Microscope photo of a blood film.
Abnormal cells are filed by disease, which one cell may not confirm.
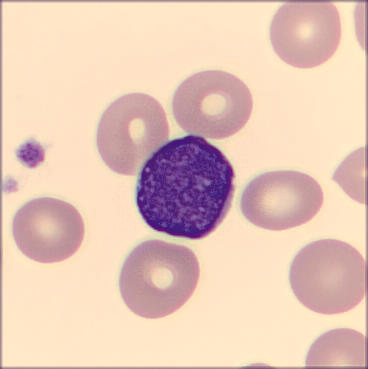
This is a lymphoblast.